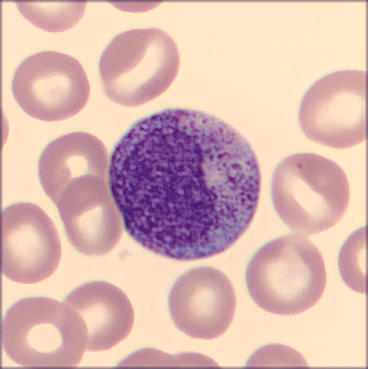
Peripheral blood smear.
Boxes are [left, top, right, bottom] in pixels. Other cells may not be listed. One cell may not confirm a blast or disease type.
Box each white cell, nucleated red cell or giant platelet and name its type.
Myelocyte: [106, 105, 261, 260]